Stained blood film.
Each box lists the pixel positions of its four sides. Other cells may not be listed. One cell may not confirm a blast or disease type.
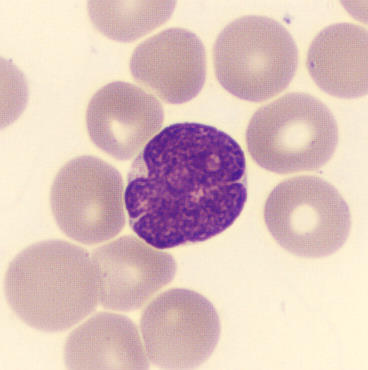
left=124, top=120, right=250, bottom=249: myeloblast